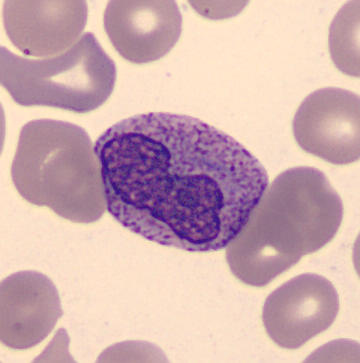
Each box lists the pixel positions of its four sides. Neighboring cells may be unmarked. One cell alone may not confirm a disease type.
Peripheral blood smear.
Metamyelocyte: left=92, top=106, right=264, bottom=255